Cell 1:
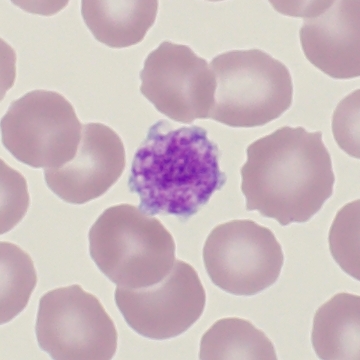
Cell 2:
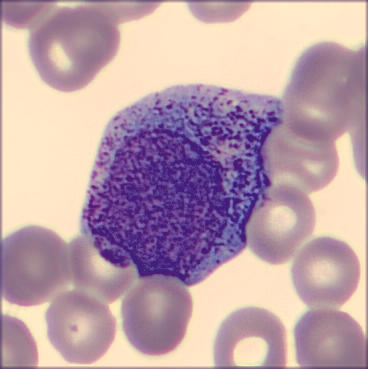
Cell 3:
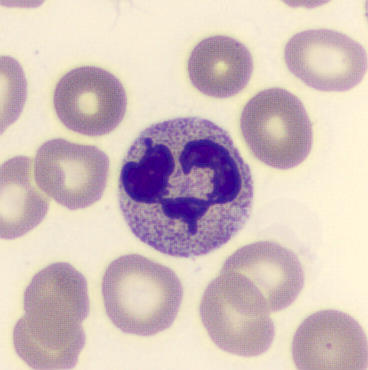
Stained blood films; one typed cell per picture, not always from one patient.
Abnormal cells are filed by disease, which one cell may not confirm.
Cell 1: giant platelet
Cell 2: promyelocyte
Cell 3: neutrophil